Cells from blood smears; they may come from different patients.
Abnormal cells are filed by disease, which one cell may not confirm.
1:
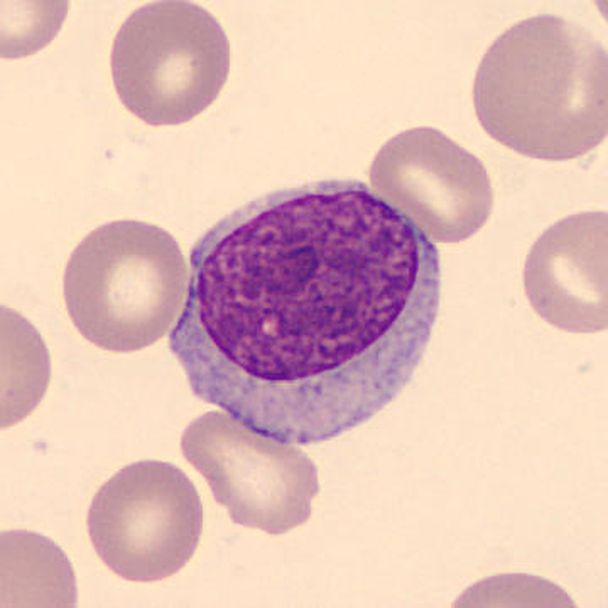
Myeloblast.
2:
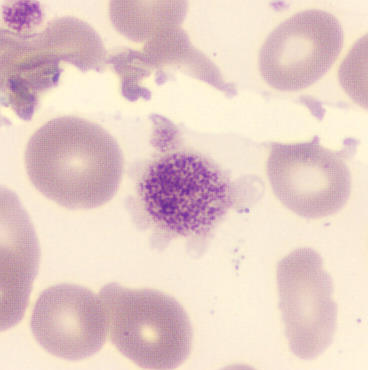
Giant platelet.
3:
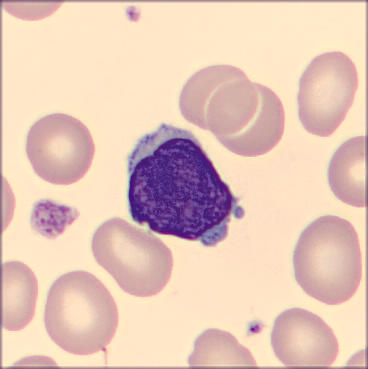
Sézary cell.
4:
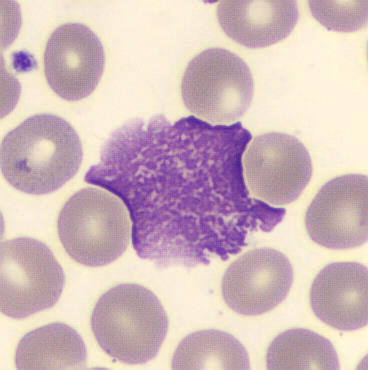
Lysed cell.